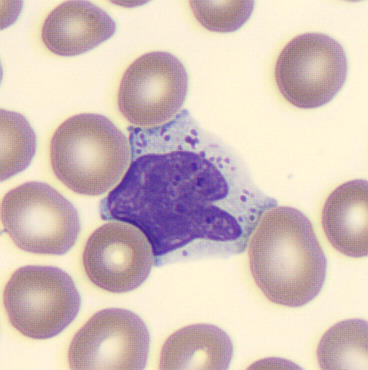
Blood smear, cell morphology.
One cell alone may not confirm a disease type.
Classified as a large granular lymphocyte.